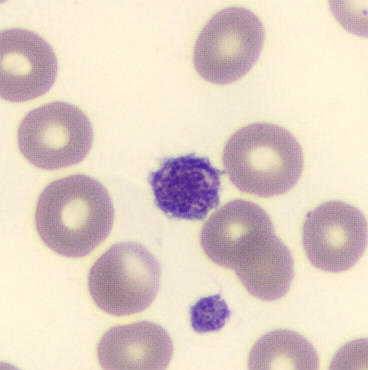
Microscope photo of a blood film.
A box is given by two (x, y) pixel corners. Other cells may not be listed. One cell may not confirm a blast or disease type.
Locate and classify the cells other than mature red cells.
Giant platelet: (147, 153)-(224, 221)